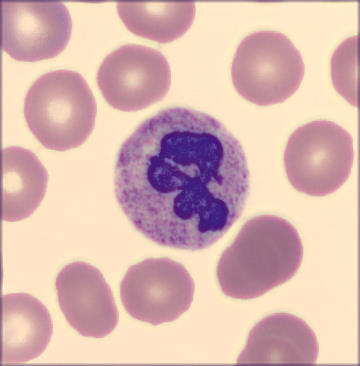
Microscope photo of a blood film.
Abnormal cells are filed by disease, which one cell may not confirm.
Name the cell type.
The cell is a neutrophil.